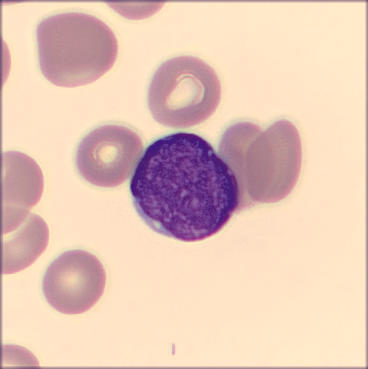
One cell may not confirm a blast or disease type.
Stained blood film.
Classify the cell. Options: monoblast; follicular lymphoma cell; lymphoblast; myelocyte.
Lymphoblast.